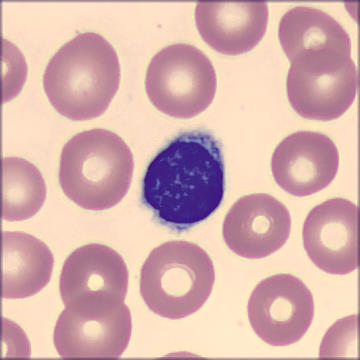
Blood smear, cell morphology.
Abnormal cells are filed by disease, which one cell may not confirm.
The cell is a chronic lymphocytic leukemia cell.